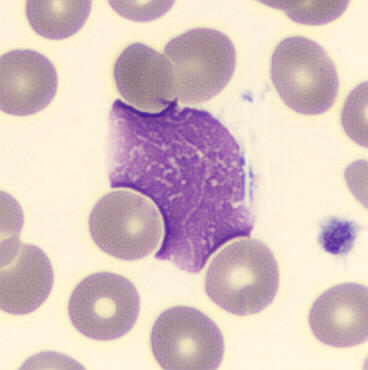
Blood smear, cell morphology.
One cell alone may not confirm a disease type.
Lysed cell.